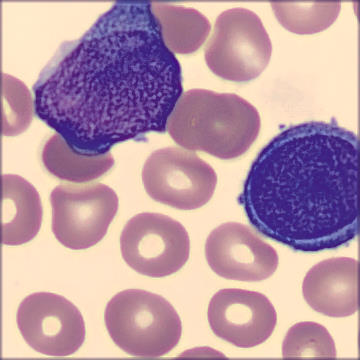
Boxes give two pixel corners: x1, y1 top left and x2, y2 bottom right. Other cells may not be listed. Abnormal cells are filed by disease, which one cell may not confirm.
Microscope photo of a blood film.
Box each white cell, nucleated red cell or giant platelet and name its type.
Acute promyelocytic leukemia (AML-M3) cell: x1=31 y1=4 x2=182 y2=152
Acute promyelocytic leukemia (AML-M3) cell: x1=241 y1=109 x2=360 y2=242